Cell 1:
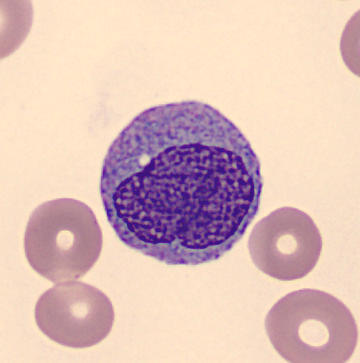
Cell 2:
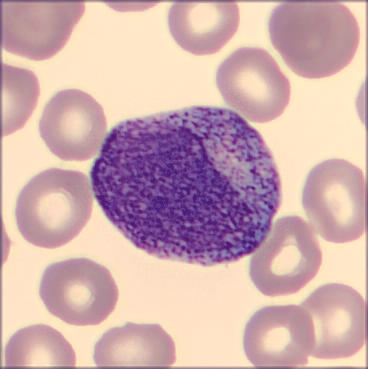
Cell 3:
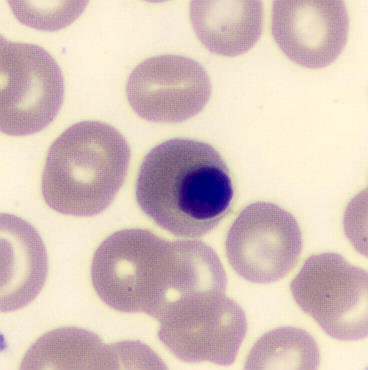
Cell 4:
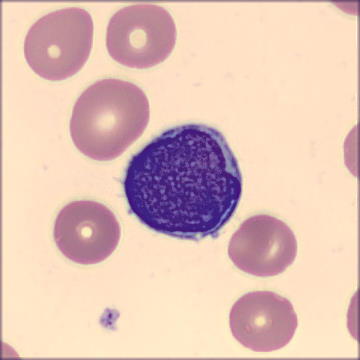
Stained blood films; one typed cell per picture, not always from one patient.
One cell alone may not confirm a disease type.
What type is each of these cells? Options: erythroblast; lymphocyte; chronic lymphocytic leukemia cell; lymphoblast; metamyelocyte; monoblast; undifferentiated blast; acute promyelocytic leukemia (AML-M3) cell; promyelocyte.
Cell 1: monoblast
Cell 2: promyelocyte
Cell 3: erythroblast
Cell 4: lymphoblast